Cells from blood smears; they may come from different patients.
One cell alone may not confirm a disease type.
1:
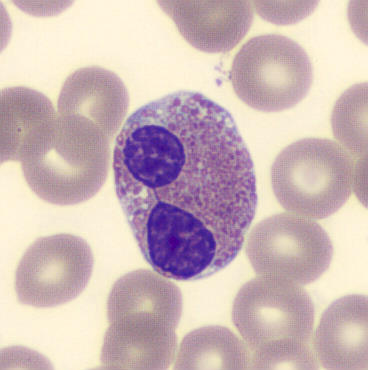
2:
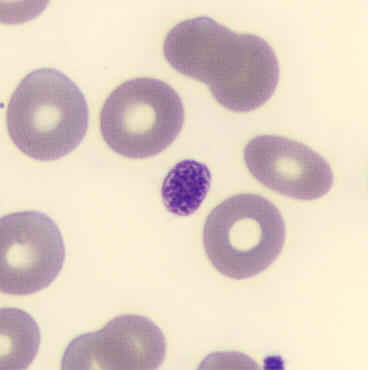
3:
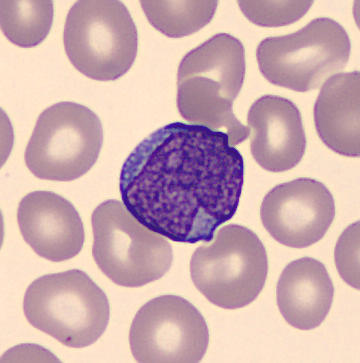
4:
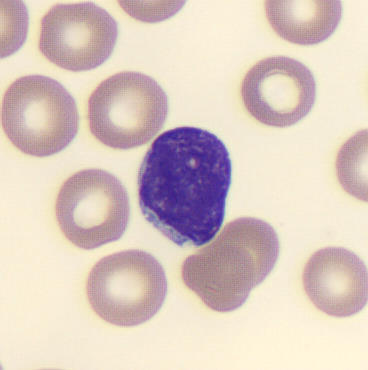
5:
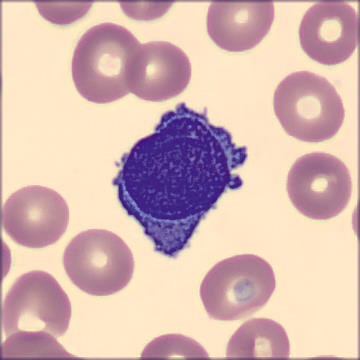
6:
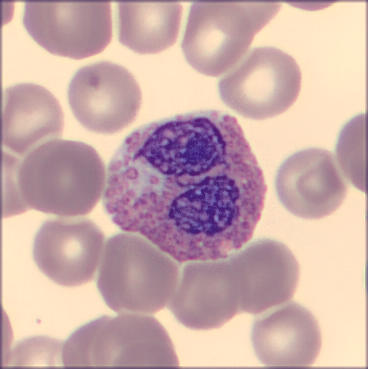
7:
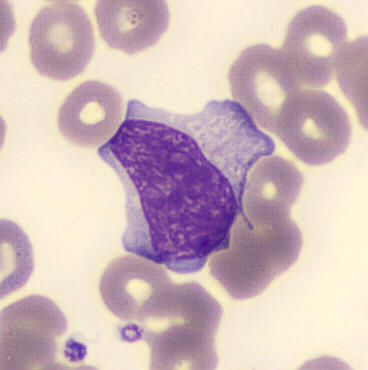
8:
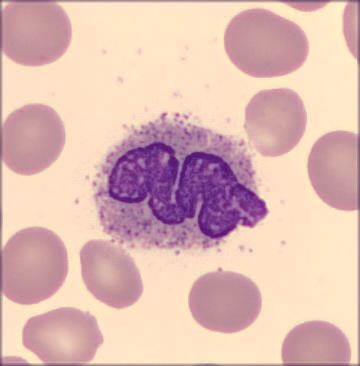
1: eosinophil
2: giant platelet
3: lymphoblast
4: lymphoblast
5: acute promyelocytic leukemia (AML-M3) cell
6: eosinophil
7: hyperbasophilic/activated lymphocyte
8: lysed cell